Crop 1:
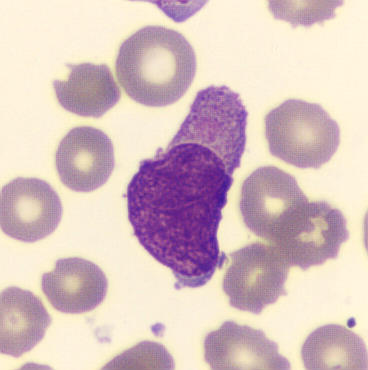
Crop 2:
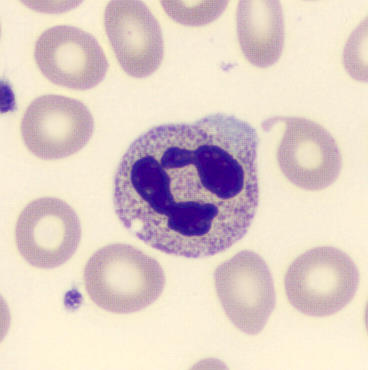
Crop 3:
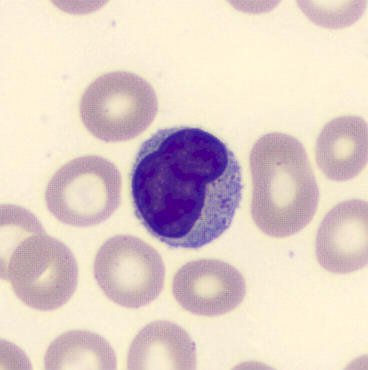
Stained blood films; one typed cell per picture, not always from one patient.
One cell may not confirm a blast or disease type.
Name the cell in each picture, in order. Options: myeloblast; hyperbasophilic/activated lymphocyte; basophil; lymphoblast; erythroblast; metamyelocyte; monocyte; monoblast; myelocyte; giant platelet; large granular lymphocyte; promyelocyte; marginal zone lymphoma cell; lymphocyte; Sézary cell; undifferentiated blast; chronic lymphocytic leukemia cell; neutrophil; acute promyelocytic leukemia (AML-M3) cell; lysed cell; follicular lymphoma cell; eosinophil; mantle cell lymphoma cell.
Crop 1: acute promyelocytic leukemia (AML-M3) cell
Crop 2: neutrophil
Crop 3: lymphocyte